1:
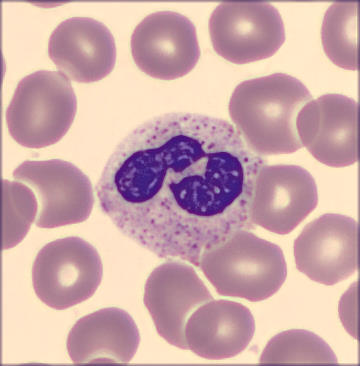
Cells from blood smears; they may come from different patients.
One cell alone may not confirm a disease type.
Neutrophil.
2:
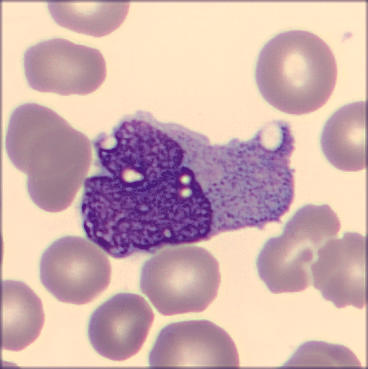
Monocyte.
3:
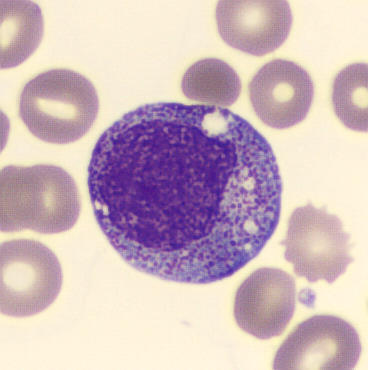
Promyelocyte.
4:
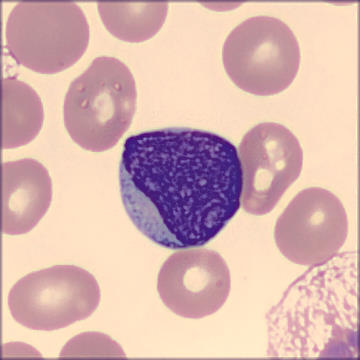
Undifferentiated blast.